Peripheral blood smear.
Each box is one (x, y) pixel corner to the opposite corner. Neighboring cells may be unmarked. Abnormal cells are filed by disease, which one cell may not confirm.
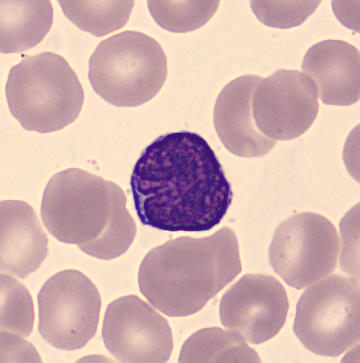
(127, 129) to (233, 236): Sézary cell